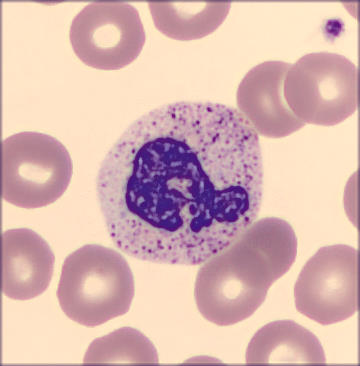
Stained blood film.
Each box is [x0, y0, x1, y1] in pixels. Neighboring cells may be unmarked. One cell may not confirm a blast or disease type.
Neutrophil: [95, 99, 263, 269]